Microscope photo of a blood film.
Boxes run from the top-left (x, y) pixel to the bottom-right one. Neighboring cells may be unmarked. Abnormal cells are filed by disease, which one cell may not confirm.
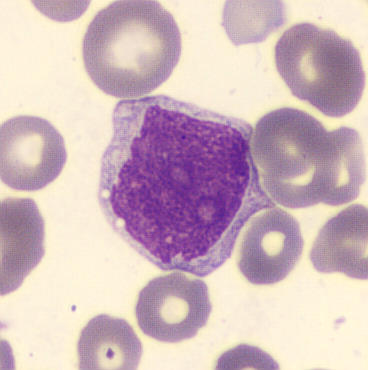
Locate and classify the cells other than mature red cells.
Monoblast: (95, 90) to (256, 276)